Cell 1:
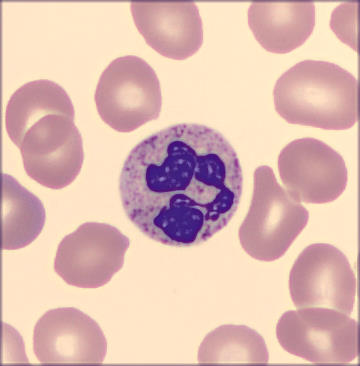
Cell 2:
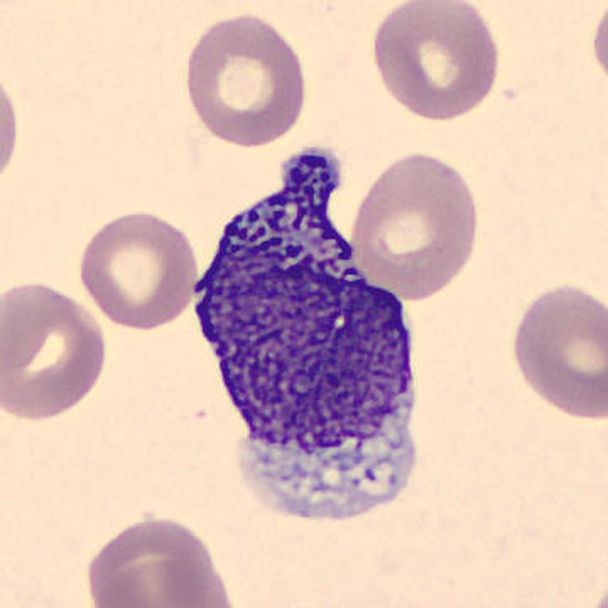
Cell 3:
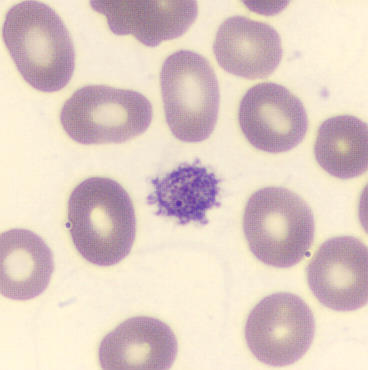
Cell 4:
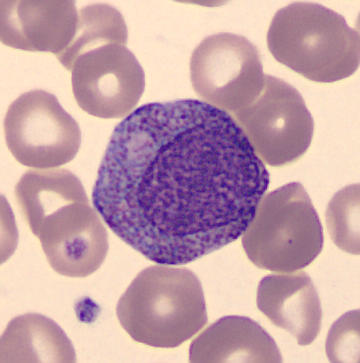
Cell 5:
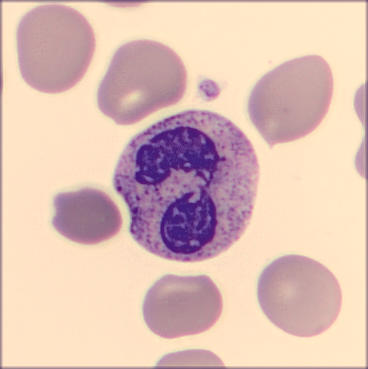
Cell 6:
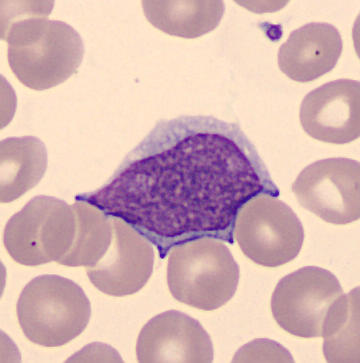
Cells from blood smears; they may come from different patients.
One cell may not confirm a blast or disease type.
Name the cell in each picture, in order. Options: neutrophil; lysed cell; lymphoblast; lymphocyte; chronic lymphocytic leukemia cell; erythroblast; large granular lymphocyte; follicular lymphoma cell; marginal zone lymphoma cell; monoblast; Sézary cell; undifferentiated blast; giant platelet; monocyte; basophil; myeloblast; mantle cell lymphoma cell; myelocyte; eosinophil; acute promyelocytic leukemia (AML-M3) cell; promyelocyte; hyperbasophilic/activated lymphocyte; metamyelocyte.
Cell 1: neutrophil
Cell 2: myeloblast
Cell 3: giant platelet
Cell 4: promyelocyte
Cell 5: neutrophil
Cell 6: mantle cell lymphoma cell